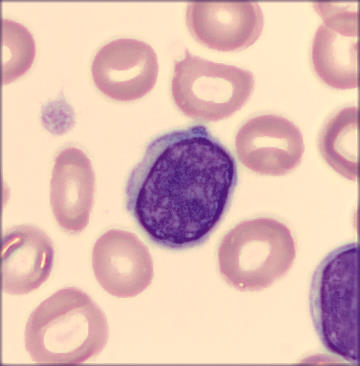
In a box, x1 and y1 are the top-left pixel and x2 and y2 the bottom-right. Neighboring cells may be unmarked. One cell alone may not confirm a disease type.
Peripheral blood smear.
Chronic lymphocytic leukemia cell: x1=124 y1=123 x2=237 y2=250